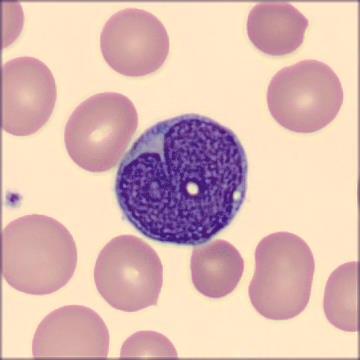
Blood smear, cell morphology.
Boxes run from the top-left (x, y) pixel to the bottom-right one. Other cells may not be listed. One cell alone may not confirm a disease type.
Undifferentiated blast: (114, 112) to (250, 248)